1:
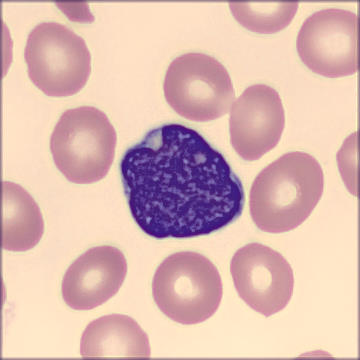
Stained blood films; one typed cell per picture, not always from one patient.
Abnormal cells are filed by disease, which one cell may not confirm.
Undifferentiated blast.
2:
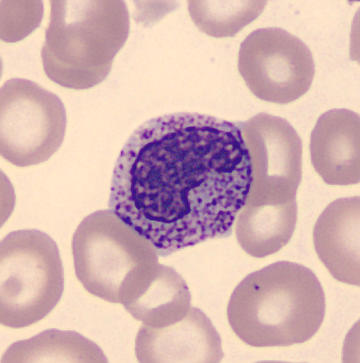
Metamyelocyte.
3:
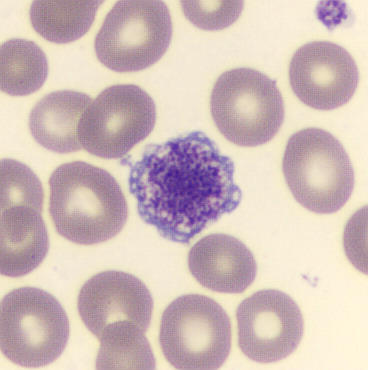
Giant platelet.
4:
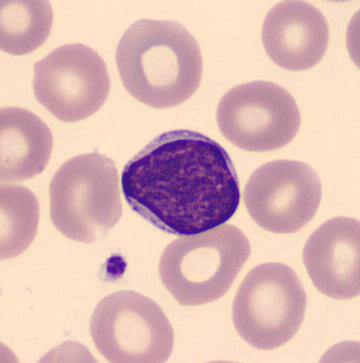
Chronic lymphocytic leukemia cell.